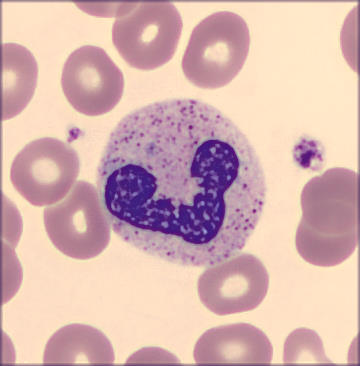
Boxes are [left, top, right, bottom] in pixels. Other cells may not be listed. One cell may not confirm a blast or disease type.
Stained blood film.
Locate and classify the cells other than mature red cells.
Neutrophil: [95, 97, 267, 269]